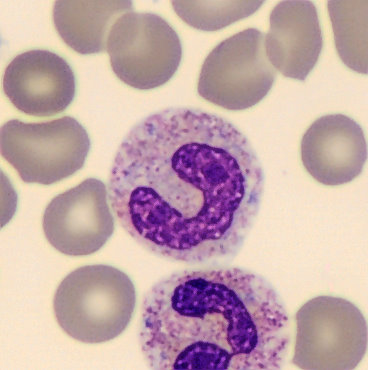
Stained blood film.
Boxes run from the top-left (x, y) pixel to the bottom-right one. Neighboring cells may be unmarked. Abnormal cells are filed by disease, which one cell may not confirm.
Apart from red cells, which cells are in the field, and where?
Neutrophil: (108, 104) to (266, 264)
Neutrophil: (137, 264) to (290, 370)